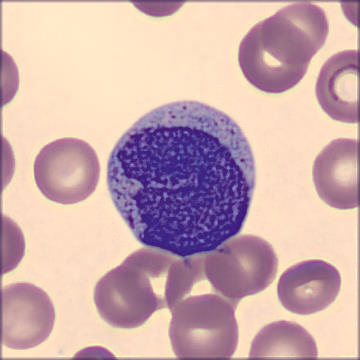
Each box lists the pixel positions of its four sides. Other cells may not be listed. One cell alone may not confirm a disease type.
Microscope photo of a blood film.
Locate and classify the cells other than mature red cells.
Acute promyelocytic leukemia (AML-M3) cell: left=104, top=98, right=258, bottom=257